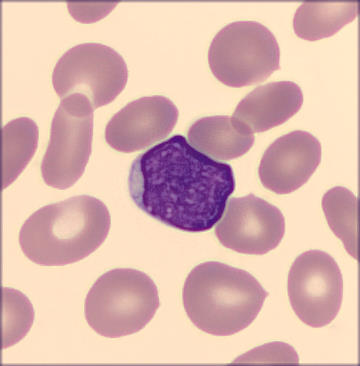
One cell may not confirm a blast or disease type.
Stained blood film.
Lymphoblast.